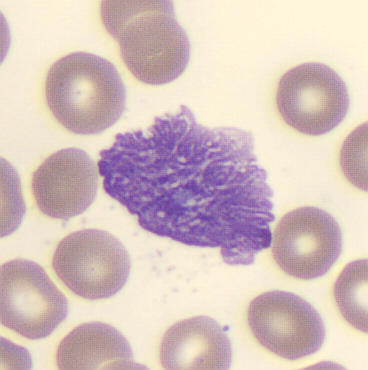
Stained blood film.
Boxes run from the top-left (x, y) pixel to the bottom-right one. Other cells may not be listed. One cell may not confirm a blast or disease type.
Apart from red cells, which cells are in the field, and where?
Lysed cell: (95, 104) to (278, 267)